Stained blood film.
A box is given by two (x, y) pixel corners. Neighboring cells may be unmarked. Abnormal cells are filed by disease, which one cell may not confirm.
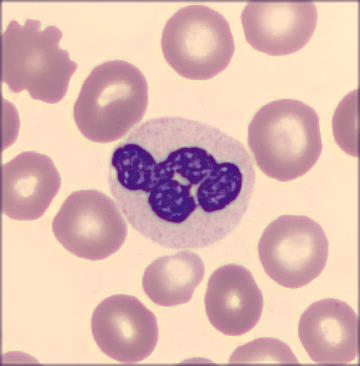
Neutrophil: (107, 115)-(256, 252)